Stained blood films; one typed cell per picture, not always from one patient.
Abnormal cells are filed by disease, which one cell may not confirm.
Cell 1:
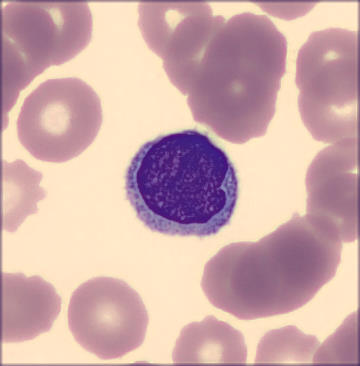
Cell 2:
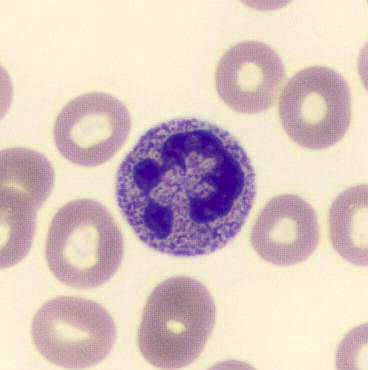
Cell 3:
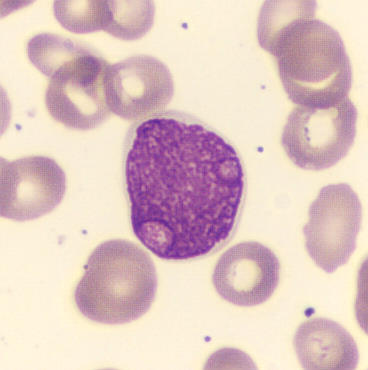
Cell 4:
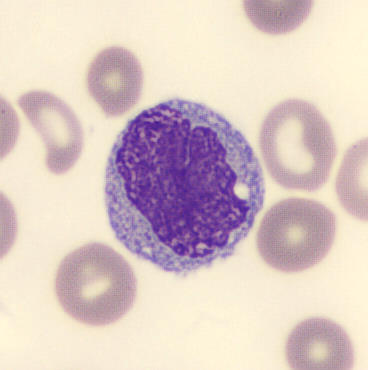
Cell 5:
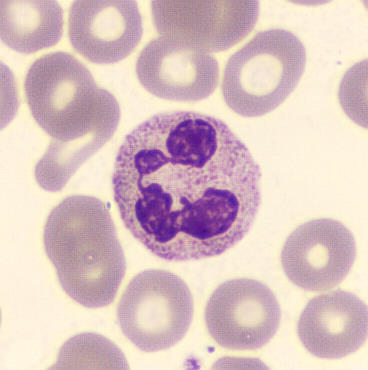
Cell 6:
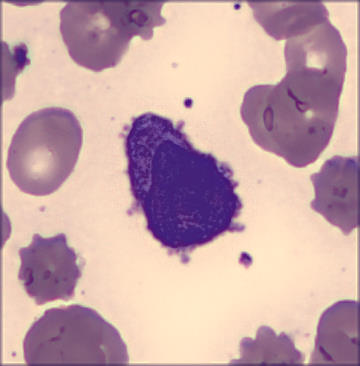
Cell 1: follicular lymphoma cell
Cell 2: neutrophil
Cell 3: lymphoblast
Cell 4: monocyte
Cell 5: neutrophil
Cell 6: acute promyelocytic leukemia (AML-M3) cell